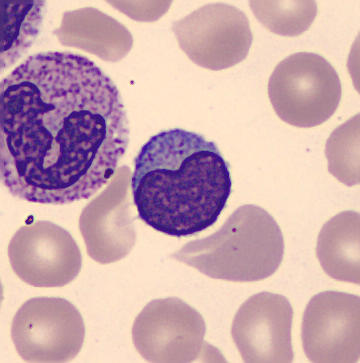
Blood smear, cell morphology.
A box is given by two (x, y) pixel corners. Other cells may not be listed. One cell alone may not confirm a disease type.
Neutrophil: (2, 52)-(118, 199)
Large granular lymphocyte: (129, 124)-(233, 239)